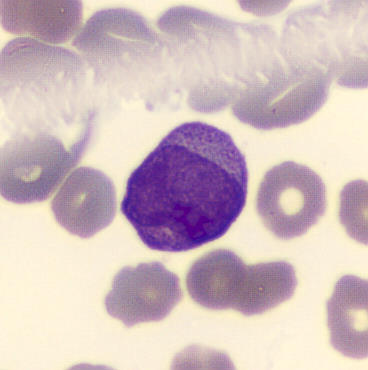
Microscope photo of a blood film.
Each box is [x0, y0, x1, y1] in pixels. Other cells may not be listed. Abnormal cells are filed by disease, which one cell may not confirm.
Acute promyelocytic leukemia (AML-M3) cell: [120, 119, 253, 255]